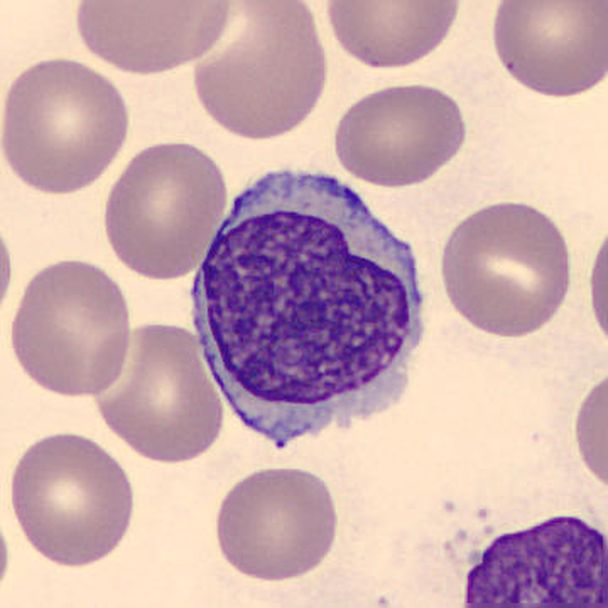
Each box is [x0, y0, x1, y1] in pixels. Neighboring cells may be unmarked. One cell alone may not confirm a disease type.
Blood smear, cell morphology.
Marginal zone lymphoma cell: [192, 168, 428, 444]